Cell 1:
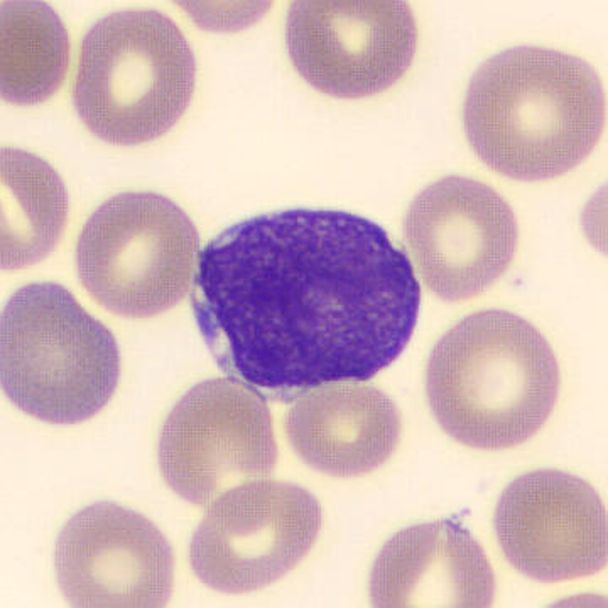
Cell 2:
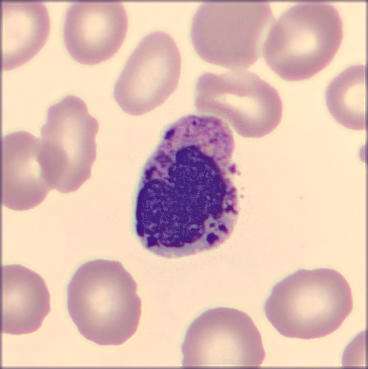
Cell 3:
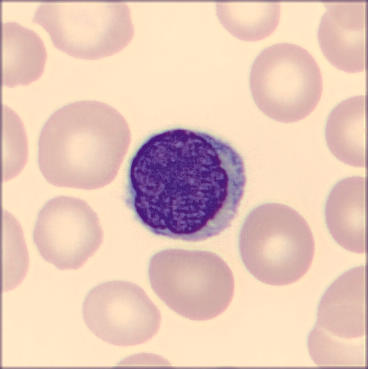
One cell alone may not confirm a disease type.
Separate pictures from peripheral blood smears.
Cell 1: undifferentiated blast
Cell 2: basophil
Cell 3: Sézary cell